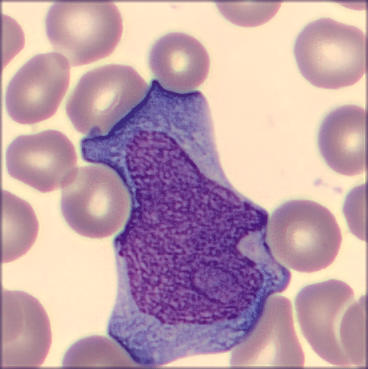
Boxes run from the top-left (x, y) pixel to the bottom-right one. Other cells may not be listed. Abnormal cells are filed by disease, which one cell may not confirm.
Microscope photo of a blood film.
Myeloblast: (87, 81) to (287, 363)